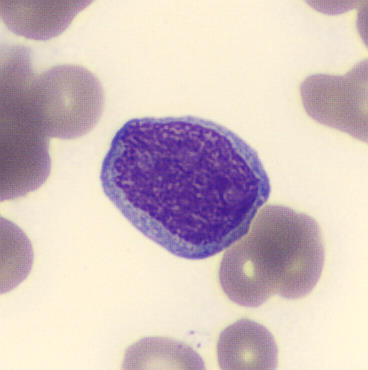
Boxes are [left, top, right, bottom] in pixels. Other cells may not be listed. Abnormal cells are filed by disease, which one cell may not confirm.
Peripheral blood smear.
Undifferentiated blast: [97, 111, 272, 261]